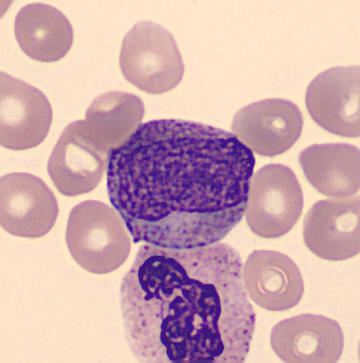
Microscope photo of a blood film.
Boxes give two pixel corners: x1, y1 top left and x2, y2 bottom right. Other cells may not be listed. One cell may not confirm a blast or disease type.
Myelocyte: x1=103 y1=116 x2=255 y2=253